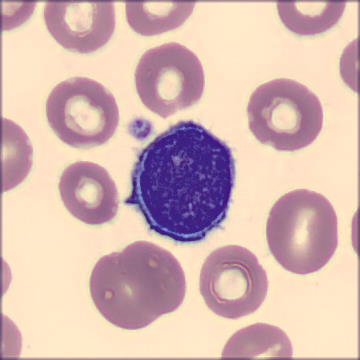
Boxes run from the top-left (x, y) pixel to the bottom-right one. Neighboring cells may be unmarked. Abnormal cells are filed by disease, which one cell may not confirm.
Blood smear, cell morphology.
Lymphocyte: (128, 119) to (238, 244)